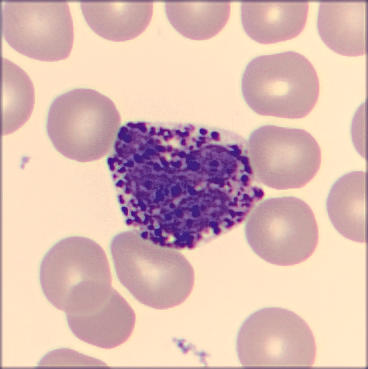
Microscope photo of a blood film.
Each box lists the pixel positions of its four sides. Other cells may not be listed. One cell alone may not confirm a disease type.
Basophil: left=104, top=117, right=257, bottom=252